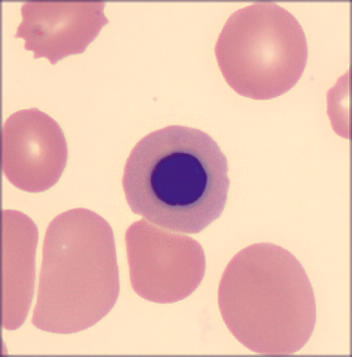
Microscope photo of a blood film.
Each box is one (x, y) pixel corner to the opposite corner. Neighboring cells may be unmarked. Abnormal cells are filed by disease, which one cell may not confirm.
Erythroblast: (122, 124) to (229, 233)